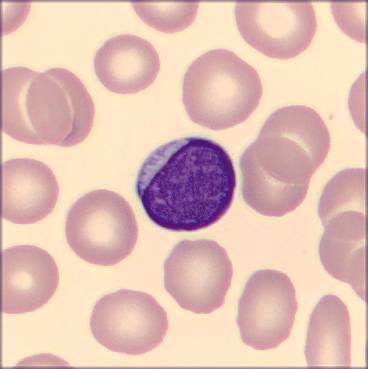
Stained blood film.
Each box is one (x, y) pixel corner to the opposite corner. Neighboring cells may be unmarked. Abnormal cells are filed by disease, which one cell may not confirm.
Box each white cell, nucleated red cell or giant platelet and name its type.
Lymphocyte: (134, 133) to (237, 233)